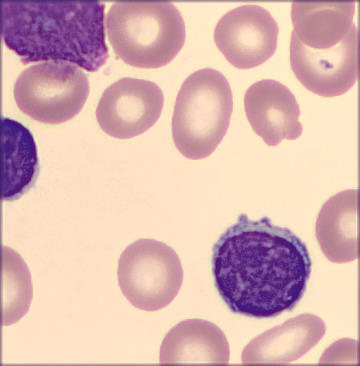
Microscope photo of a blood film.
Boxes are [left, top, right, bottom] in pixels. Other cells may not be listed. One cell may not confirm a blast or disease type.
Lysed cell: [0, 0, 130, 121]
Chronic lymphocytic leukemia cell: [211, 213, 310, 319]